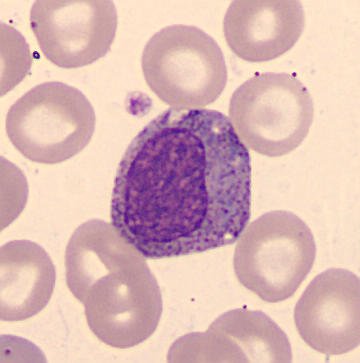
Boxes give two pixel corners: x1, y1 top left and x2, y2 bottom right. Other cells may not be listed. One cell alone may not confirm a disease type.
Stained blood film.
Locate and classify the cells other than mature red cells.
Myelocyte: x1=109 y1=106 x2=252 y2=258